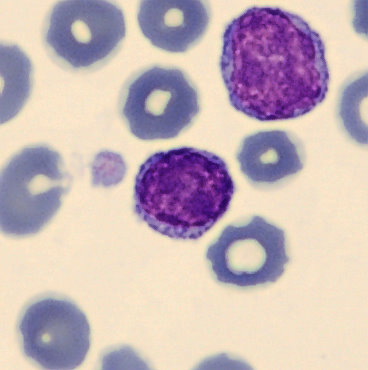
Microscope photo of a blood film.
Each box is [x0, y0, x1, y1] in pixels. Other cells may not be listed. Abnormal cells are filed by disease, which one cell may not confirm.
Chronic lymphocytic leukemia cell: [131, 143, 236, 241]
Chronic lymphocytic leukemia cell: [173, 350, 274, 370]
Chronic lymphocytic leukemia cell: [217, 2, 331, 124]
3 cells are marked: chronic lymphocytic leukemia cell (3).